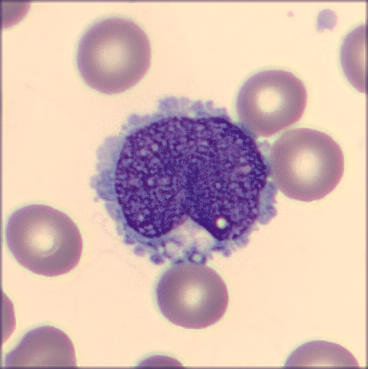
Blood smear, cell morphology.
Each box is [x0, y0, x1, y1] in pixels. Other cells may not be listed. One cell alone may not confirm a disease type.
Lymphoblast: [90, 92, 277, 268]